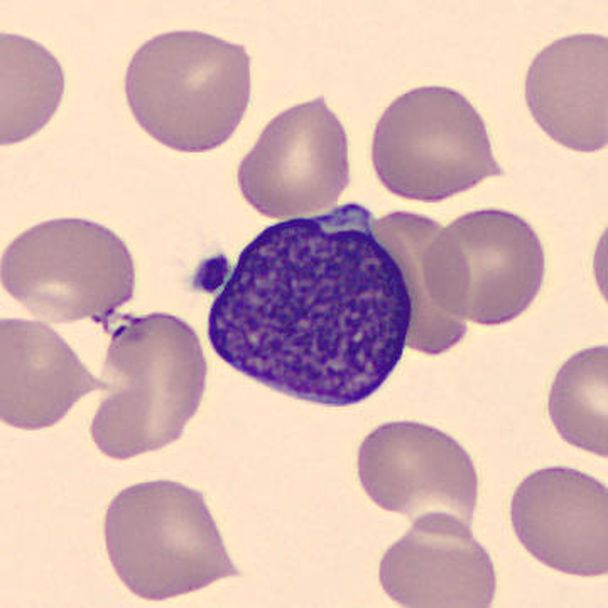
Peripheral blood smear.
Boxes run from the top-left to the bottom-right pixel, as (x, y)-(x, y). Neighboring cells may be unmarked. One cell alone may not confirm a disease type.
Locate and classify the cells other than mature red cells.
Undifferentiated blast: (207, 200)-(413, 410)